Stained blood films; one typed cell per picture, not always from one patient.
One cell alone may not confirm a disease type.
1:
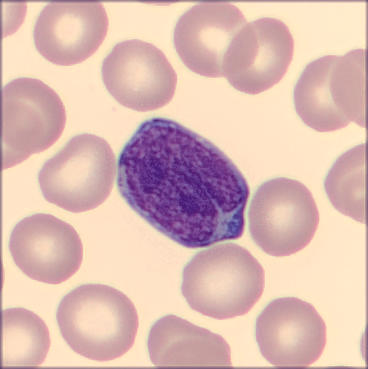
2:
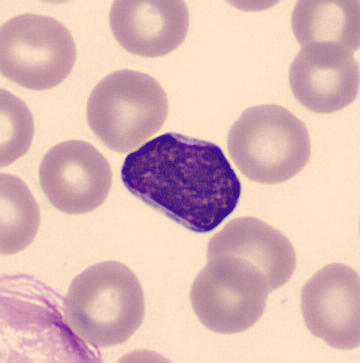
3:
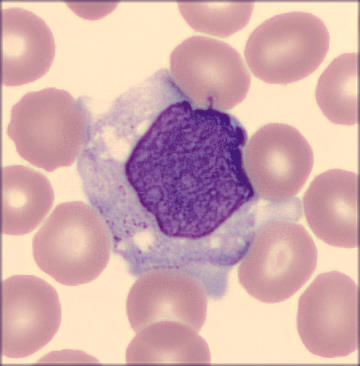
1: lymphocyte
2: chronic lymphocytic leukemia cell
3: monocyte